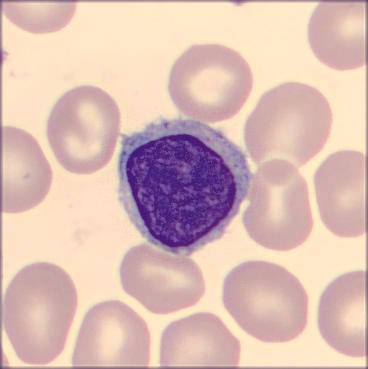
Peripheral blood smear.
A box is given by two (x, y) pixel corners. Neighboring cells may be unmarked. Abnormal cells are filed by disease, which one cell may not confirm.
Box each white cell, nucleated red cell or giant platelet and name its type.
Large granular lymphocyte: (115, 115)-(251, 257)